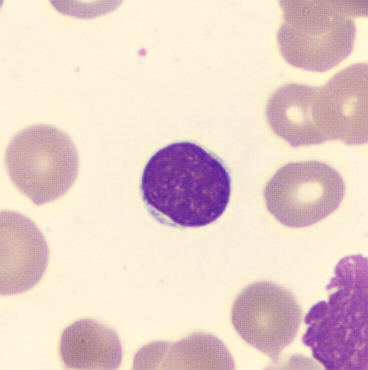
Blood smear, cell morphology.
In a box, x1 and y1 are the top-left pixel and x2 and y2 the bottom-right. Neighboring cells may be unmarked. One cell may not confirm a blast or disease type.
Follicular lymphoma cell: x1=139 y1=137 x2=232 y2=231
Lysed cell: x1=306 y1=227 x2=368 y2=355